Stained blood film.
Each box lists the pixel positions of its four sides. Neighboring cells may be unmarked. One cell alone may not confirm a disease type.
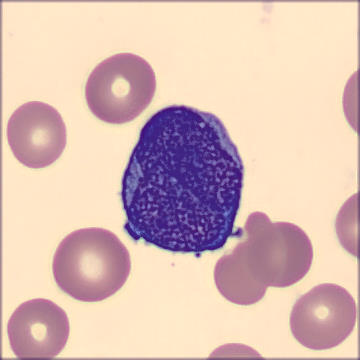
left=118, top=104, right=247, bottom=255: acute promyelocytic leukemia (AML-M3) cell